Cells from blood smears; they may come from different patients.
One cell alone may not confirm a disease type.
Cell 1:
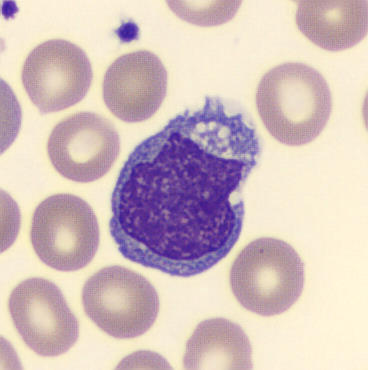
Monocyte.
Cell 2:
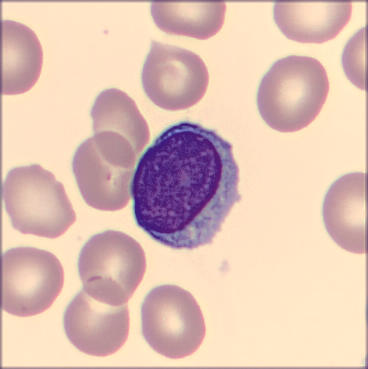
Chronic lymphocytic leukemia cell.
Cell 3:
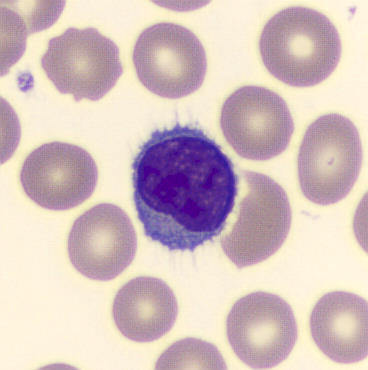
Lymphocyte.
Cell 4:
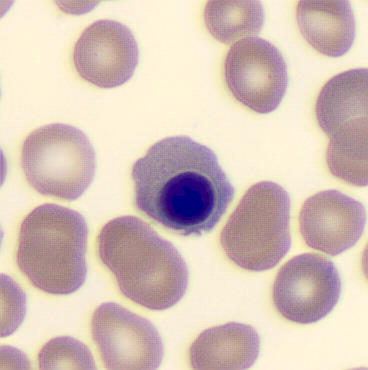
Erythroblast.